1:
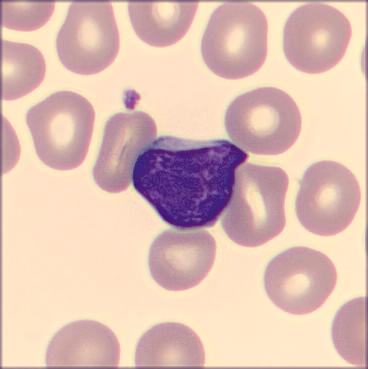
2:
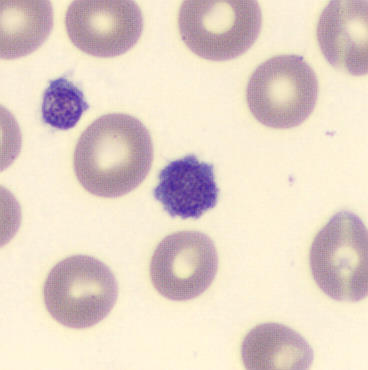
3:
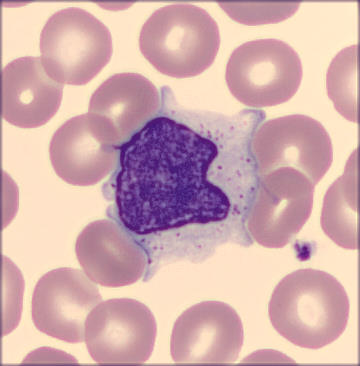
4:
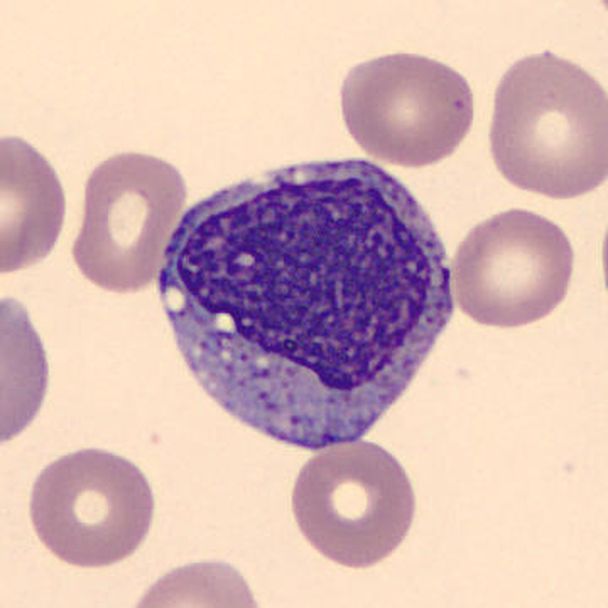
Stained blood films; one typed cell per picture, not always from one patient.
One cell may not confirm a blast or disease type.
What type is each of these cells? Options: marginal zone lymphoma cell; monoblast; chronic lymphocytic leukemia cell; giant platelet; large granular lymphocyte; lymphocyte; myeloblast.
1: chronic lymphocytic leukemia cell
2: giant platelet
3: large granular lymphocyte
4: monoblast